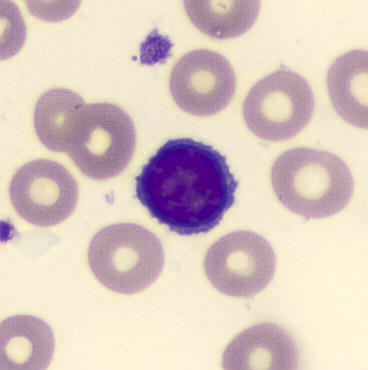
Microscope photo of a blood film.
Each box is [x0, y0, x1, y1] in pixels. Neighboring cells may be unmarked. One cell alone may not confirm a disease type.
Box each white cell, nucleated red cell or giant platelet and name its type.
Lymphocyte: [134, 134, 240, 237]